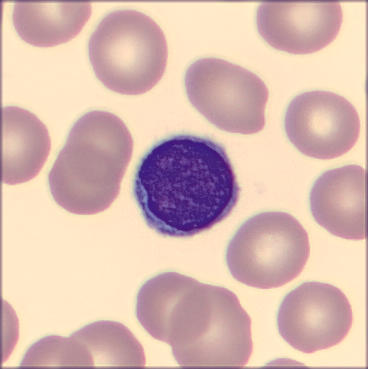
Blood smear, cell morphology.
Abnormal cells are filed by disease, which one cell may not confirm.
Classified as a lymphocyte.